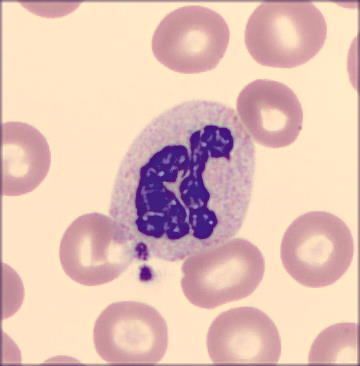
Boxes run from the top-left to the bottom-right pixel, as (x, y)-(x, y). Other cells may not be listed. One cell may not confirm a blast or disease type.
Microscope photo of a blood film.
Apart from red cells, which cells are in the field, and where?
Neutrophil: (109, 98)-(255, 263)